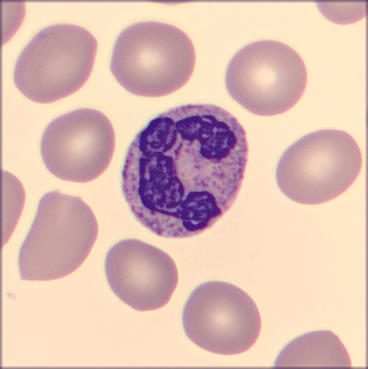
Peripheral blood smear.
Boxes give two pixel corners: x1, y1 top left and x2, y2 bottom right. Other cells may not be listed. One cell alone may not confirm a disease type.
Neutrophil: x1=120 y1=100 x2=250 y2=242